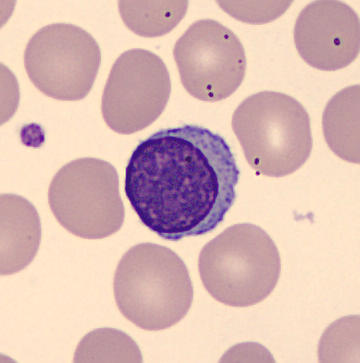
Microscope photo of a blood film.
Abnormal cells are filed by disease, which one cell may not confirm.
Large granular lymphocyte.